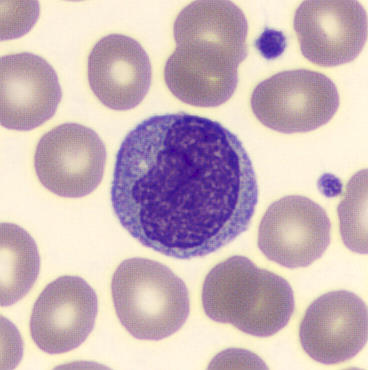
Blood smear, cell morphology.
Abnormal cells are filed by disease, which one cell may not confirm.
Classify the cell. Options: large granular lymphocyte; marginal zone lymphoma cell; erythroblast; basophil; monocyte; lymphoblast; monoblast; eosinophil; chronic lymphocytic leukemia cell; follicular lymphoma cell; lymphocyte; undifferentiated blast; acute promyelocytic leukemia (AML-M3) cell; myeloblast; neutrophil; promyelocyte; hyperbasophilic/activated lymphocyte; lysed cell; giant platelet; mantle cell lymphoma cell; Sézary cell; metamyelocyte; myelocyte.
This is a monocyte.